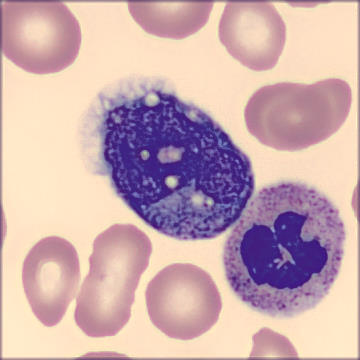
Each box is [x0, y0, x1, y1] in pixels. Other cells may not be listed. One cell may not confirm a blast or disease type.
Stained blood film.
Monocyte: [77, 74, 257, 244]
Neutrophil: [220, 179, 347, 317]